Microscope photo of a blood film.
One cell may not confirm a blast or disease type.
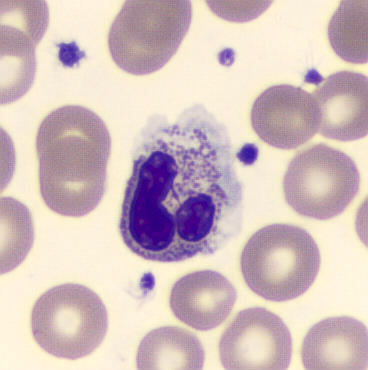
Cell type: neutrophil.